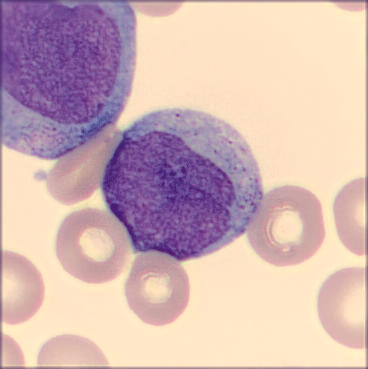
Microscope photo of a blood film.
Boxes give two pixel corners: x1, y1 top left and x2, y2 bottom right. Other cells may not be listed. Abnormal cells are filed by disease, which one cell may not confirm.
Lysed cell: x1=0 y1=0 x2=130 y2=180
Monoblast: x1=99 y1=104 x2=262 y2=263